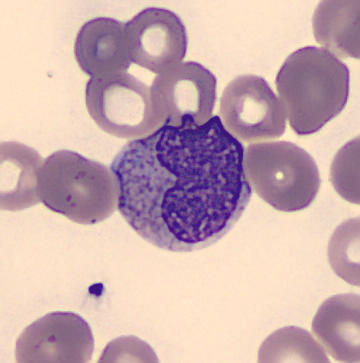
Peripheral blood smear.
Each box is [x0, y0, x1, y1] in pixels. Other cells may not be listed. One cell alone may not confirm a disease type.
Metamyelocyte: [110, 114, 253, 255]